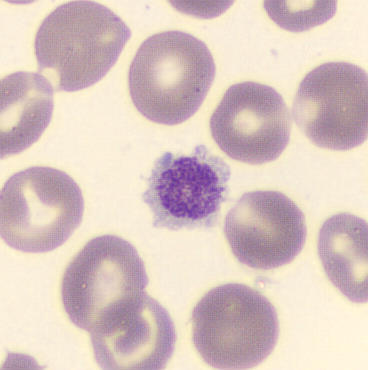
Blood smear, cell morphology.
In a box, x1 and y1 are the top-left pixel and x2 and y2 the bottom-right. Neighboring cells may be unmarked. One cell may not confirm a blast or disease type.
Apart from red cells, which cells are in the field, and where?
Giant platelet: x1=141 y1=146 x2=234 y2=233